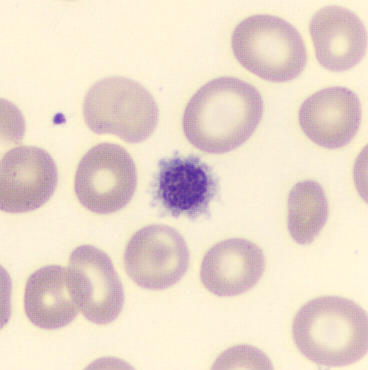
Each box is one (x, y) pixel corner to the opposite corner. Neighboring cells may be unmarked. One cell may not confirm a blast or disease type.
Peripheral blood smear.
(145, 153) to (221, 221): giant platelet